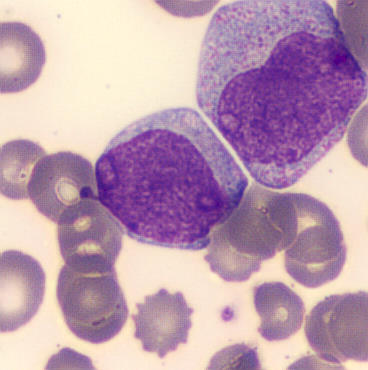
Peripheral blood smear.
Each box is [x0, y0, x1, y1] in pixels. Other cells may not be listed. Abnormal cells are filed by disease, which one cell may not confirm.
Monoblast: [81, 104, 235, 251]
Monoblast: [193, 0, 368, 178]